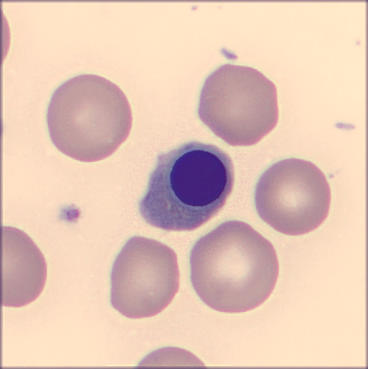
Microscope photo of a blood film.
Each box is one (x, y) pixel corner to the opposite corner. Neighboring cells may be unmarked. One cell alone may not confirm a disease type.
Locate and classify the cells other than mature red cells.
Erythroblast: (139, 138) to (233, 231)